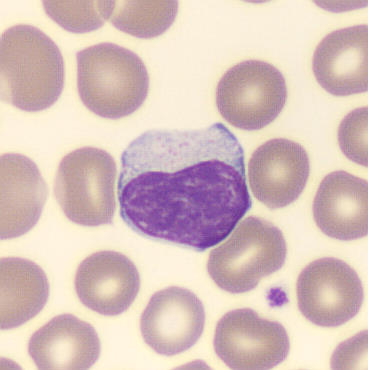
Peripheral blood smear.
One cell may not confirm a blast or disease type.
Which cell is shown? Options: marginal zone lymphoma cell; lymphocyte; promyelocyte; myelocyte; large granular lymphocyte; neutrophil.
This is a large granular lymphocyte.